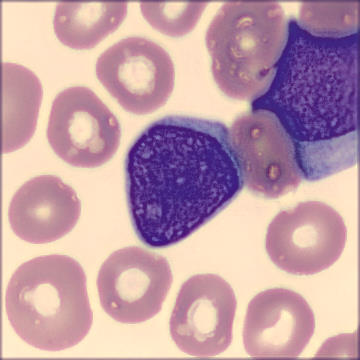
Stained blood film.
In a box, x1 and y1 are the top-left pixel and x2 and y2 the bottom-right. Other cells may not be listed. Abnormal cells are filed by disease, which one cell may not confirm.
Undifferentiated blast: x1=122 y1=113 x2=246 y2=249
Undifferentiated blast: x1=273 y1=17 x2=360 y2=164